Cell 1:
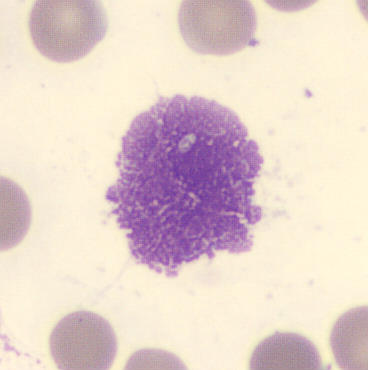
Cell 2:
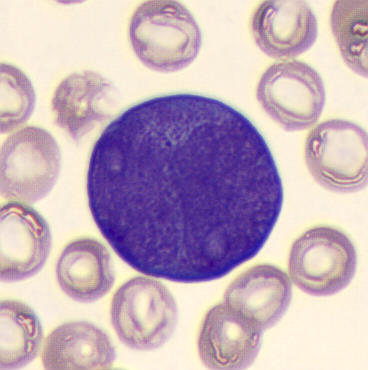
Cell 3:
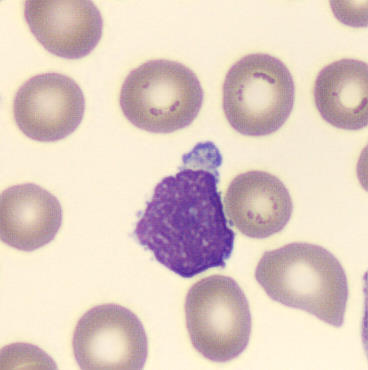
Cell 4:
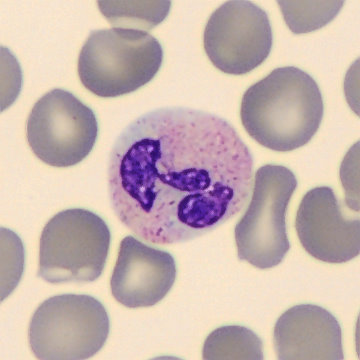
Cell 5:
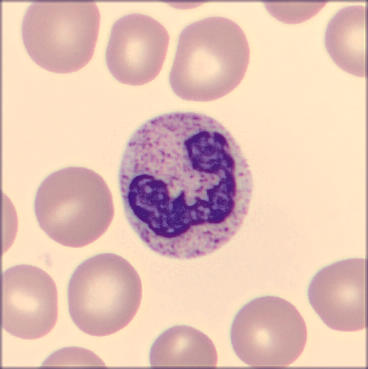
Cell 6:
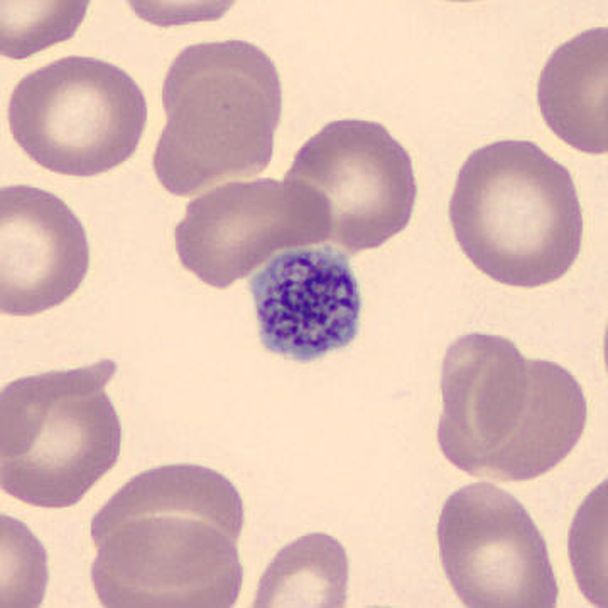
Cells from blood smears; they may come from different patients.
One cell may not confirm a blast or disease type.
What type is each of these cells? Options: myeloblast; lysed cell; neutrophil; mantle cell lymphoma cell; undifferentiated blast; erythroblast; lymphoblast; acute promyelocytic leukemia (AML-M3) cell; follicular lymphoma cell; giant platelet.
Cell 1: lysed cell
Cell 2: acute promyelocytic leukemia (AML-M3) cell
Cell 3: lymphoblast
Cell 4: neutrophil
Cell 5: neutrophil
Cell 6: giant platelet